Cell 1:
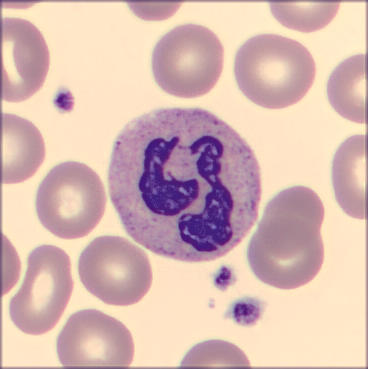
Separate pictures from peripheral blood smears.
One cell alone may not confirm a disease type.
Neutrophil.
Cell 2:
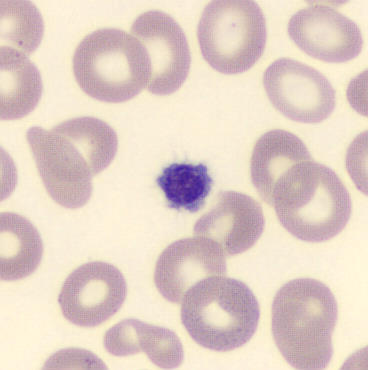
Giant platelet.